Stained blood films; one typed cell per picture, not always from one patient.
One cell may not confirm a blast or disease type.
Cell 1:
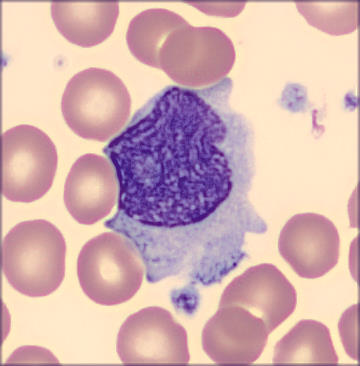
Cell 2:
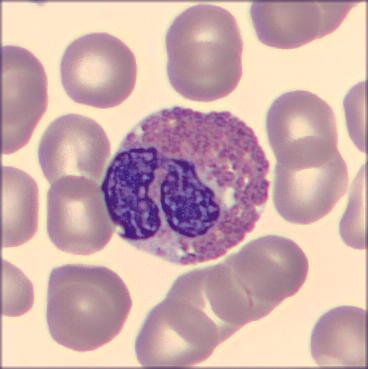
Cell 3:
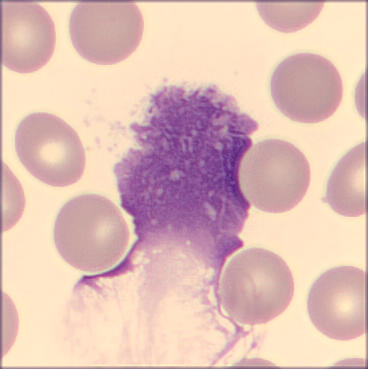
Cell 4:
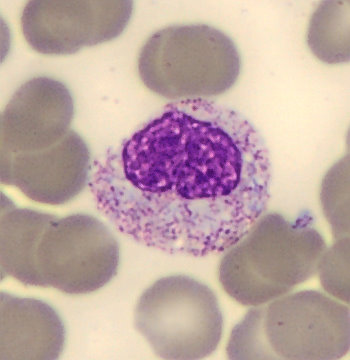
Cell 1: marginal zone lymphoma cell
Cell 2: eosinophil
Cell 3: lysed cell
Cell 4: metamyelocyte